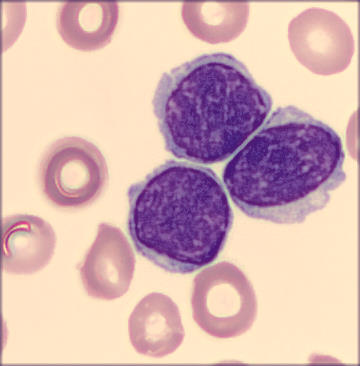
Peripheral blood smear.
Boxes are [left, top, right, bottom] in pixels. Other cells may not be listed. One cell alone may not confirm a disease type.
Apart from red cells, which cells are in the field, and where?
3 cells are marked: chronic lymphocytic leukemia cell (3).
Chronic lymphocytic leukemia cell: [126, 159, 233, 275]
Chronic lymphocytic leukemia cell: [153, 50, 271, 165]
Chronic lymphocytic leukemia cell: [222, 103, 346, 226]